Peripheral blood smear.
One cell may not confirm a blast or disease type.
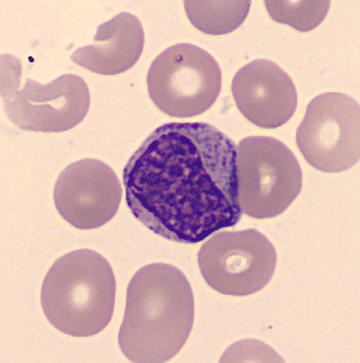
Cell type: myelocyte.